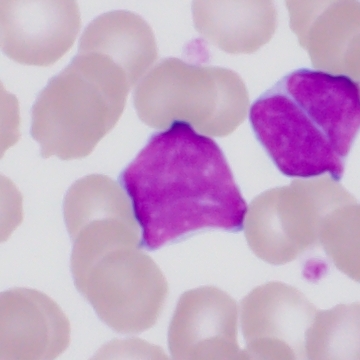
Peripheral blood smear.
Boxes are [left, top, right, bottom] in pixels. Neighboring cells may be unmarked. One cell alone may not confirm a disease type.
[120, 120, 245, 248]: follicular lymphoma cell
[249, 63, 359, 178]: follicular lymphoma cell